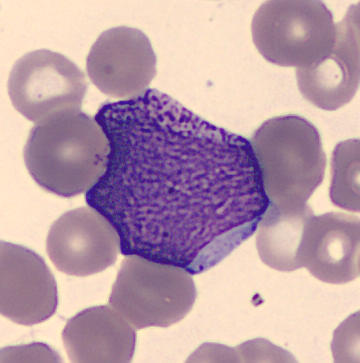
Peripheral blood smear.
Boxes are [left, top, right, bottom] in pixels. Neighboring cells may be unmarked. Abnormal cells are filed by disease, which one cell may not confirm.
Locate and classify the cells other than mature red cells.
Promyelocyte: [84, 85, 268, 277]